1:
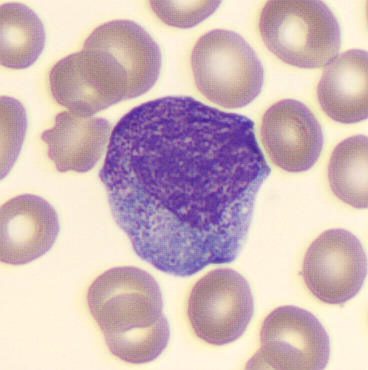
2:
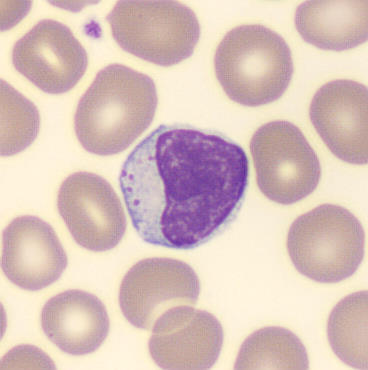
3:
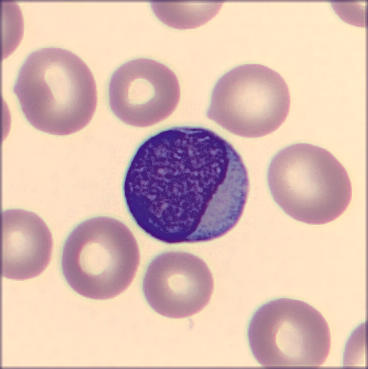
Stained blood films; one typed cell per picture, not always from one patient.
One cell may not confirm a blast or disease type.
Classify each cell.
1: promyelocyte
2: large granular lymphocyte
3: lymphocyte